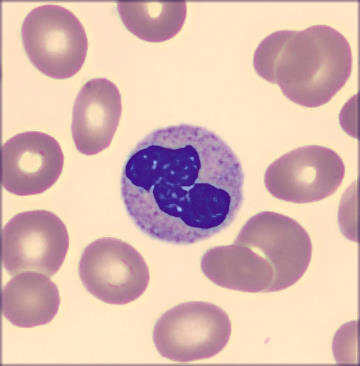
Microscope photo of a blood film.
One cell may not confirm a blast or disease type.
This is a neutrophil.